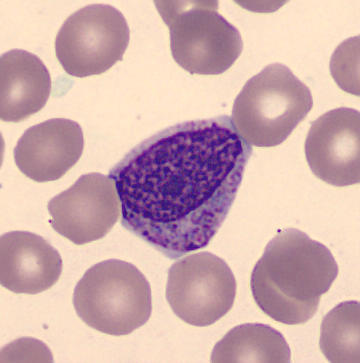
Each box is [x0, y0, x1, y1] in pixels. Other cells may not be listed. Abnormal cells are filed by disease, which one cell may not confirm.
Stained blood film.
[108, 115, 253, 259]: myelocyte